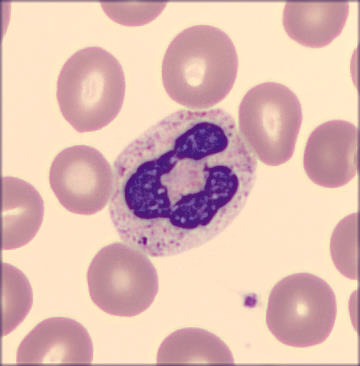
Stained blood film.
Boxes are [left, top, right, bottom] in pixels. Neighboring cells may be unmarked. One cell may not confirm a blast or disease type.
[108, 105, 256, 258]: neutrophil